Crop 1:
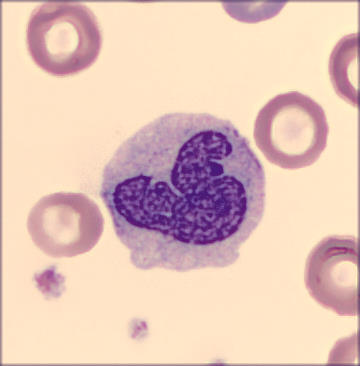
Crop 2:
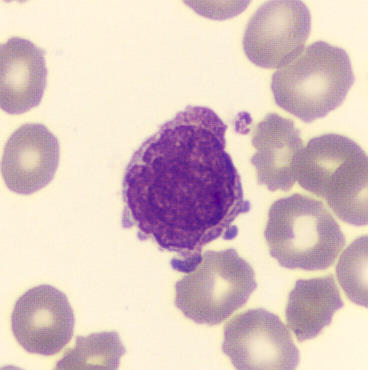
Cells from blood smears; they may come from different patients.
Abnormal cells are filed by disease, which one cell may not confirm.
Crop 1: monocyte
Crop 2: acute promyelocytic leukemia (AML-M3) cell